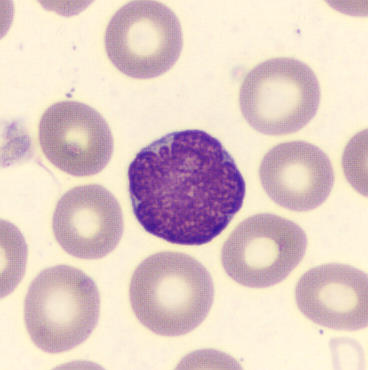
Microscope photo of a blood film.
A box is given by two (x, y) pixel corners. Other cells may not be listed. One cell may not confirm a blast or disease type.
Mantle cell lymphoma cell: (126, 125)-(247, 248)